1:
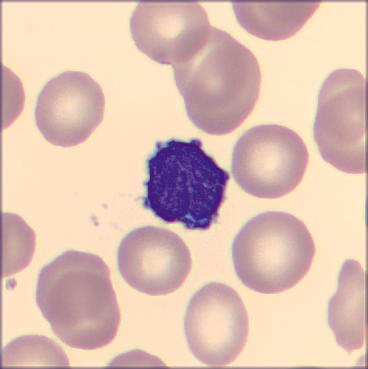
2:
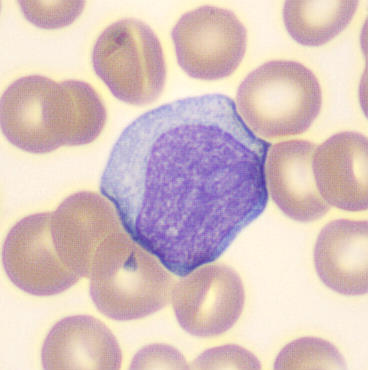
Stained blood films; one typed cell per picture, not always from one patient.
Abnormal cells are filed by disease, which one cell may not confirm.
1: lymphocyte
2: undifferentiated blast